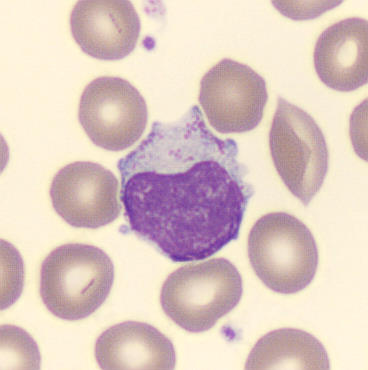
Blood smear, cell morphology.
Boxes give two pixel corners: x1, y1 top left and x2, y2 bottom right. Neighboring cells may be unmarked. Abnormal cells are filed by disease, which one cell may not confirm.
x1=113 y1=108 x2=252 y2=265: large granular lymphocyte